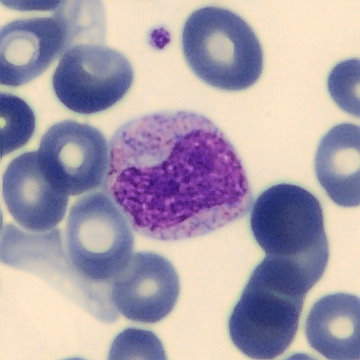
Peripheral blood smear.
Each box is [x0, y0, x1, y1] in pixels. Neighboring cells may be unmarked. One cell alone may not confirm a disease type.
Metamyelocyte: [103, 105, 251, 243]